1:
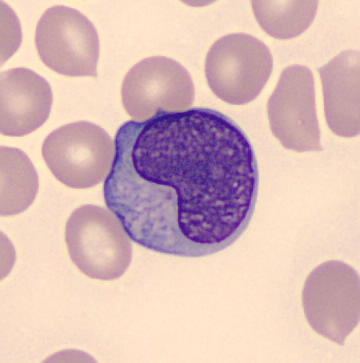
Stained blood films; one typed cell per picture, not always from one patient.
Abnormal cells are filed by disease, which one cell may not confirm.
Hyperbasophilic/activated lymphocyte.
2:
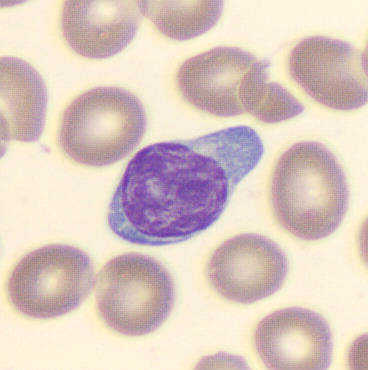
Chronic lymphocytic leukemia cell.
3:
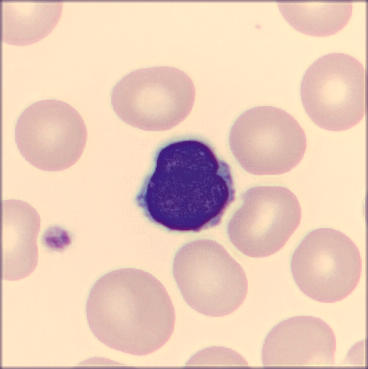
Sézary cell.